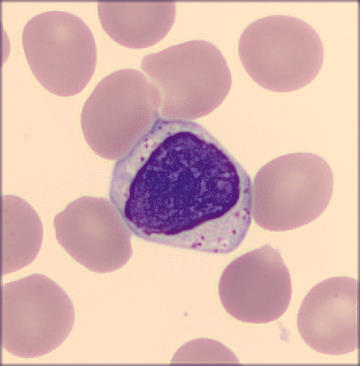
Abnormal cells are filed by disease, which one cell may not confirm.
Stained blood film.
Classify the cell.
This is a large granular lymphocyte.